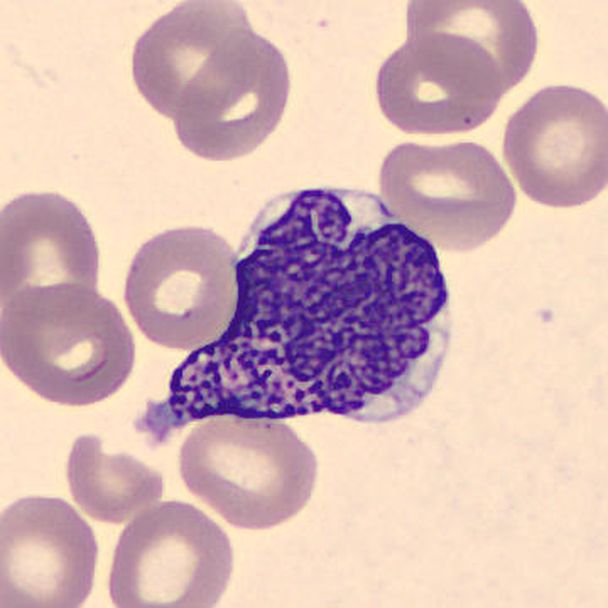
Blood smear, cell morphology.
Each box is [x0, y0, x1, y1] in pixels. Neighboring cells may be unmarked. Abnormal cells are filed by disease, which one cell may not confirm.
[161, 181, 450, 425]: large granular lymphocyte